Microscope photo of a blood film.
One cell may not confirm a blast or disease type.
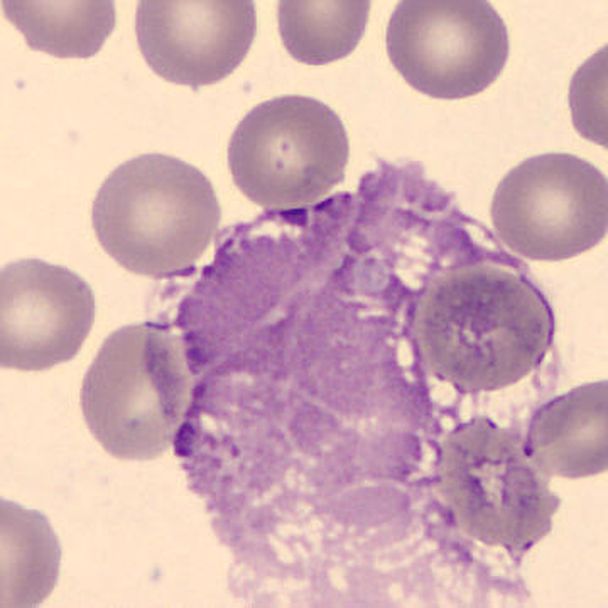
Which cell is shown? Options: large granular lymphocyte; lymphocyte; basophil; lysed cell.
Lysed cell.